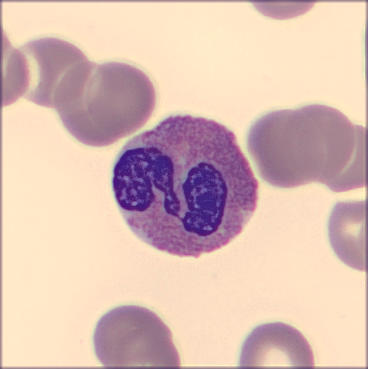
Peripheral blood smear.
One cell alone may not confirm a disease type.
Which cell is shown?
The cell is an eosinophil.